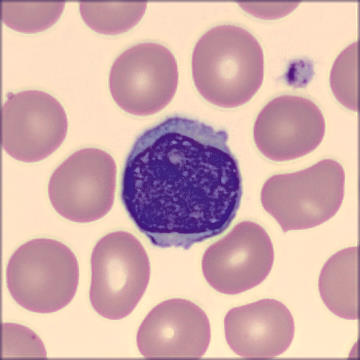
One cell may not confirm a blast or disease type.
Peripheral blood smear.
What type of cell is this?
The cell is a chronic lymphocytic leukemia cell.